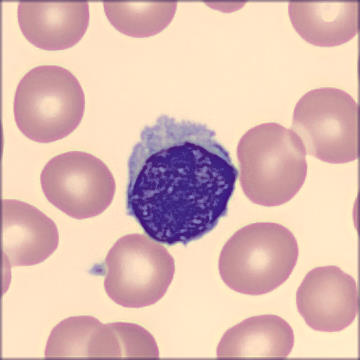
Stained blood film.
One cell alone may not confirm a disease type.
Cell type: chronic lymphocytic leukemia cell.